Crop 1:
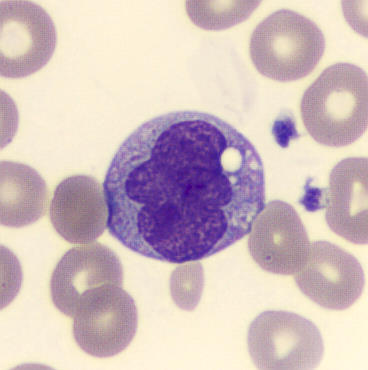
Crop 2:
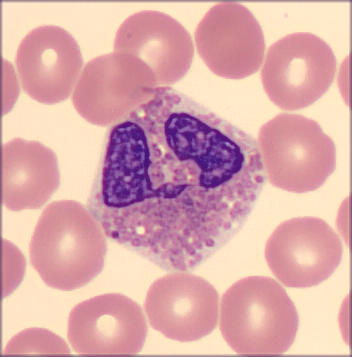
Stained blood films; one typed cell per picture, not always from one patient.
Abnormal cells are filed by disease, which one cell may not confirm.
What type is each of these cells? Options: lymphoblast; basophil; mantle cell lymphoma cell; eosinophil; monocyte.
Crop 1: monocyte
Crop 2: eosinophil